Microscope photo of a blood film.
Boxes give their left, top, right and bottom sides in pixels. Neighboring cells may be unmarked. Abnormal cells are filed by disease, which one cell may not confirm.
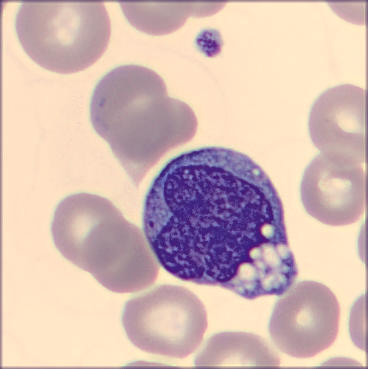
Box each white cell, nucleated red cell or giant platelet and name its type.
Monocyte: left=141, top=144, right=294, bottom=301